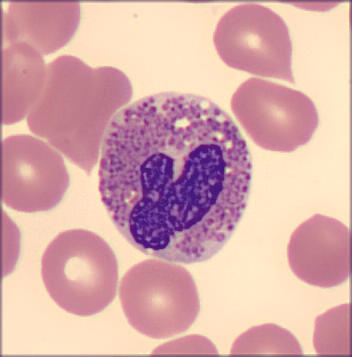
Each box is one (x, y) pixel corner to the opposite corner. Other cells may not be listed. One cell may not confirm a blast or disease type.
Blood smear, cell morphology.
(97, 87) to (254, 267): eosinophil